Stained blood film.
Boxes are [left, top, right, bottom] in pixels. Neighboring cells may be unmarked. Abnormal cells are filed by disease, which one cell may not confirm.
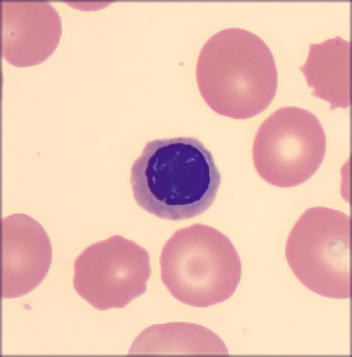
Erythroblast: [129, 134, 221, 221]